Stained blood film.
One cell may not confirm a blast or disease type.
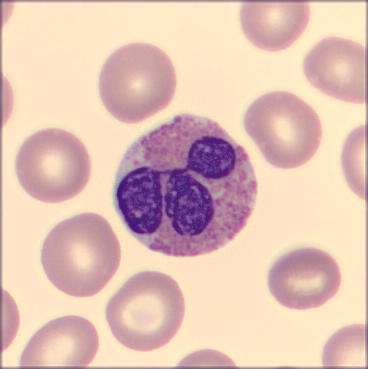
Classified as an eosinophil.